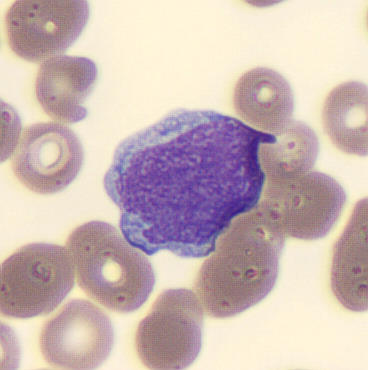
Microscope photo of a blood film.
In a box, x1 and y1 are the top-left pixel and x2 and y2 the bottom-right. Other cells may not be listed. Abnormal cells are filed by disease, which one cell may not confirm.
x1=102 y1=103 x2=267 y2=258: undifferentiated blast